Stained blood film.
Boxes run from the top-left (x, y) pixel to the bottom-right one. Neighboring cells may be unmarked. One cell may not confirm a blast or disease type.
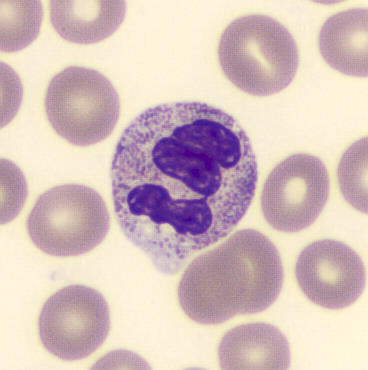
Neutrophil: (107, 98) to (260, 275)